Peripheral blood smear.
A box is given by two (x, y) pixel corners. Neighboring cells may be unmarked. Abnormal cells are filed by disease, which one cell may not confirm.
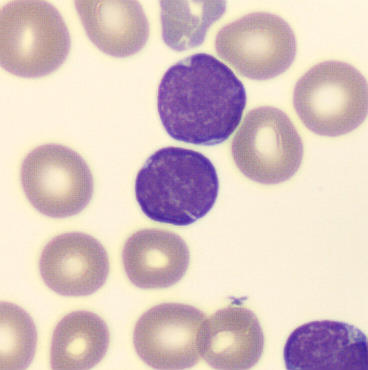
Follicular lymphoma cell: (130, 144)-(222, 227)
Follicular lymphoma cell: (153, 50)-(247, 146)
Follicular lymphoma cell: (280, 318)-(366, 369)
3 cells are marked: follicular lymphoma cell (3).